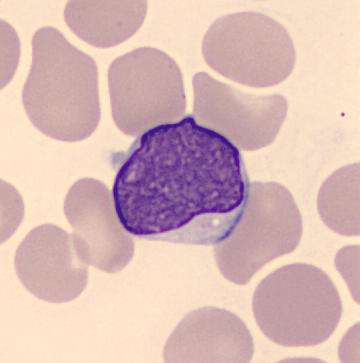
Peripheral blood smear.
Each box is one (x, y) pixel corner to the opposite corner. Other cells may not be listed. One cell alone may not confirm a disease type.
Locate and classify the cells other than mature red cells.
Mantle cell lymphoma cell: (111, 114) to (250, 246)